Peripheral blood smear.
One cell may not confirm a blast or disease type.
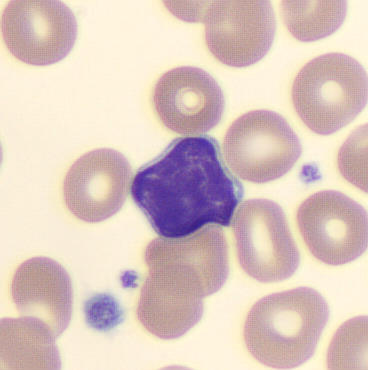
Chronic lymphocytic leukemia cell.